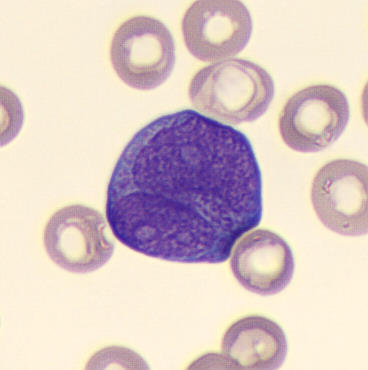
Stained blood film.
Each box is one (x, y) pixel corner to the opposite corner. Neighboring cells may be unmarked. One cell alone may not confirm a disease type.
(101, 106) to (267, 267): acute promyelocytic leukemia (AML-M3) cell